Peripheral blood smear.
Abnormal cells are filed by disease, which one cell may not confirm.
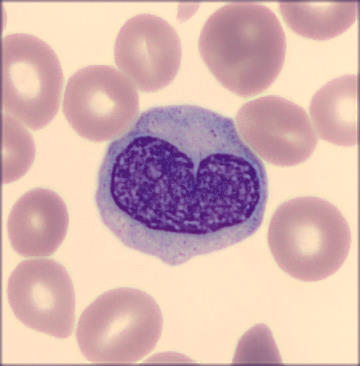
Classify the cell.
This is a monocyte.